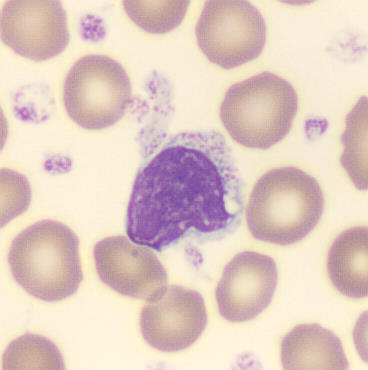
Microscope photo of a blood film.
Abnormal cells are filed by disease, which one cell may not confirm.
The cell is a large granular lymphocyte.